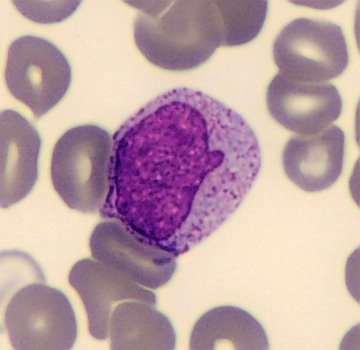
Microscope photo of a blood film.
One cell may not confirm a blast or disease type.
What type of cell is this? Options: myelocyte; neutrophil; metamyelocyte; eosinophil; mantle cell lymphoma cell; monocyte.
This is a myelocyte.